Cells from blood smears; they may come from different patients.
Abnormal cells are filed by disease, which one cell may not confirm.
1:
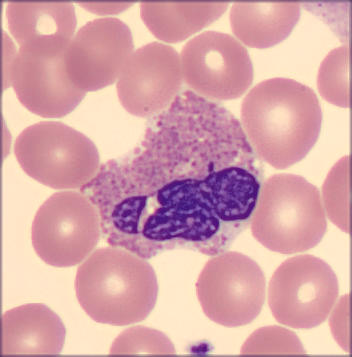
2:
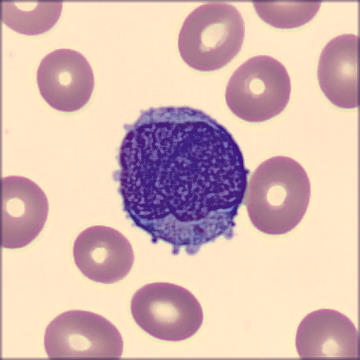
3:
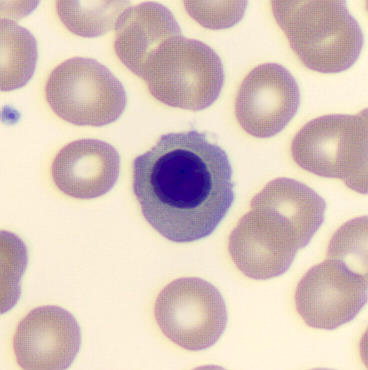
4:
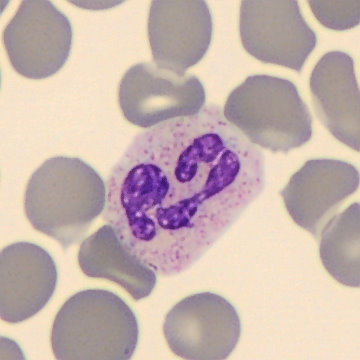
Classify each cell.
1: eosinophil
2: acute promyelocytic leukemia (AML-M3) cell
3: erythroblast
4: neutrophil